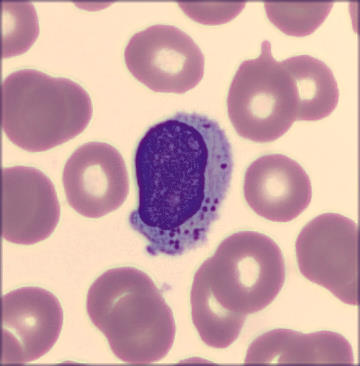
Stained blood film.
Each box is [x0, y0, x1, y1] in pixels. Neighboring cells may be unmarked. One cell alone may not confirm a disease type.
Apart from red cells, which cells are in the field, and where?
Large granular lymphocyte: [128, 108, 234, 257]